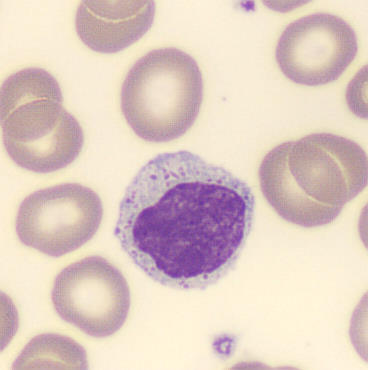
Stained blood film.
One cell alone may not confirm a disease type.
Cell type: large granular lymphocyte.